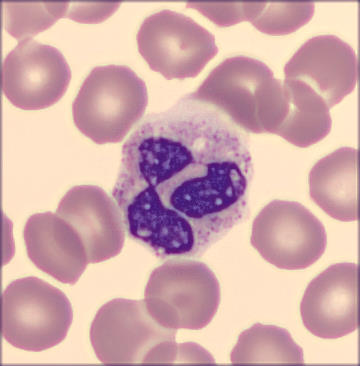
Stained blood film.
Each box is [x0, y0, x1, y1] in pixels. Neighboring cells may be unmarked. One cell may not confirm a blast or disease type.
Neutrophil: [111, 103, 253, 260]